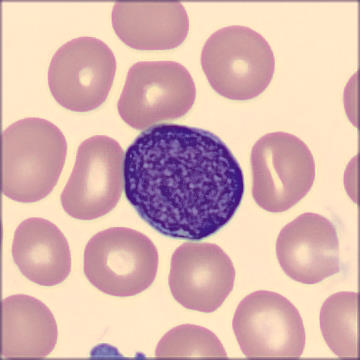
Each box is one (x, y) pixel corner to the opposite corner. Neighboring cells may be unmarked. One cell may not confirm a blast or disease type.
Blood smear, cell morphology.
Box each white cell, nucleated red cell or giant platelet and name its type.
Undifferentiated blast: (122, 120) to (245, 242)